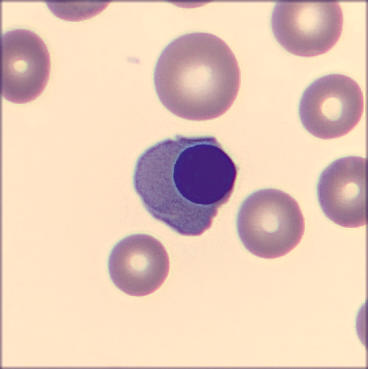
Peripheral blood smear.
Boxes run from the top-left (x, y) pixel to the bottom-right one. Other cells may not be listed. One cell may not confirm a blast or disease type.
Erythroblast: (132, 132) to (236, 235)